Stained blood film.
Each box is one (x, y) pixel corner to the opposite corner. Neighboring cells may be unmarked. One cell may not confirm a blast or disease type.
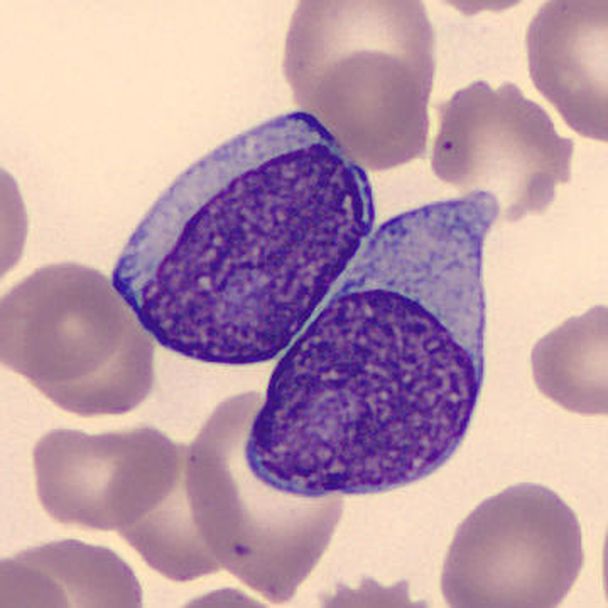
(113, 108) to (374, 366): myeloblast
(253, 203) to (490, 498): myeloblast